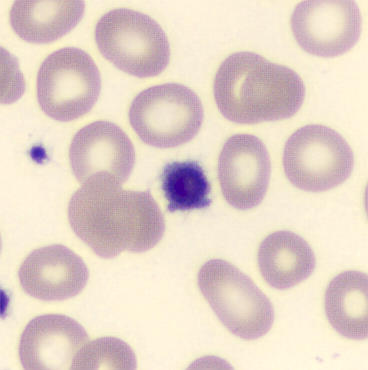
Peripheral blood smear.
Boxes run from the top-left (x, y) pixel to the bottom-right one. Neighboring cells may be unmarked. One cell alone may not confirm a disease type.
(138, 161) to (218, 214): giant platelet